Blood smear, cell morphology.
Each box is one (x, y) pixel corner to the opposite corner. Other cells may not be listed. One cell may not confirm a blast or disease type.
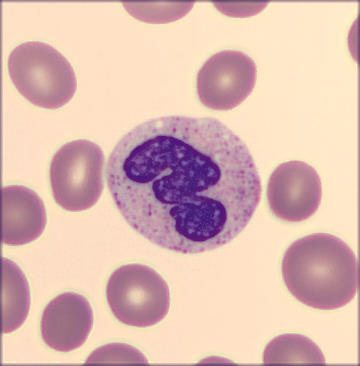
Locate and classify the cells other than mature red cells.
Neutrophil: (104, 113) to (261, 258)